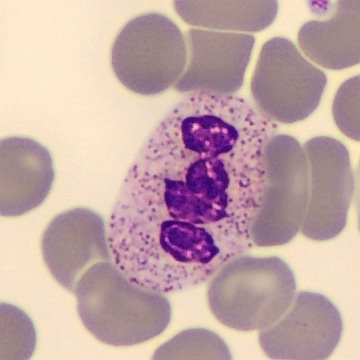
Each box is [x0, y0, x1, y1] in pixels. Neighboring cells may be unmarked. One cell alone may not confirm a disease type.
Stained blood film.
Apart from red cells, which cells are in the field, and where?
Neutrophil: [106, 88, 264, 294]